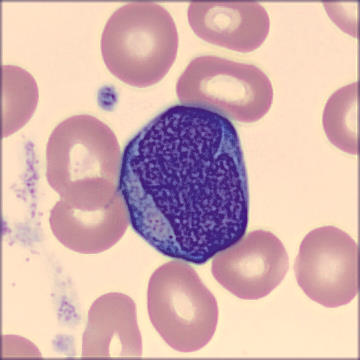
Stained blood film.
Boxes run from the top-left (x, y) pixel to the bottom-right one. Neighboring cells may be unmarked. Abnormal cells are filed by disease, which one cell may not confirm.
Myeloblast: (118, 103) to (253, 263)